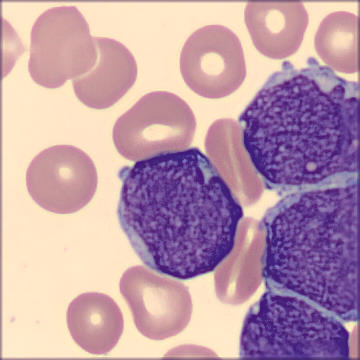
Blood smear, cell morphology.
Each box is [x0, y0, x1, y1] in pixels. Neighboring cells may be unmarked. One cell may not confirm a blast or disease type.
3 cells are marked: undifferentiated blast (3).
[114, 145, 243, 280]: undifferentiated blast
[237, 58, 360, 192]: undifferentiated blast
[255, 179, 359, 325]: undifferentiated blast